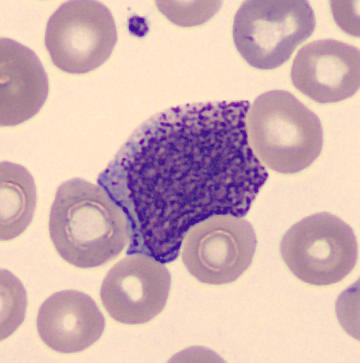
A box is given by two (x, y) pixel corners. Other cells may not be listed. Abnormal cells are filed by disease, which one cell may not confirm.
Stained blood film.
Promyelocyte: (98, 75)-(264, 241)